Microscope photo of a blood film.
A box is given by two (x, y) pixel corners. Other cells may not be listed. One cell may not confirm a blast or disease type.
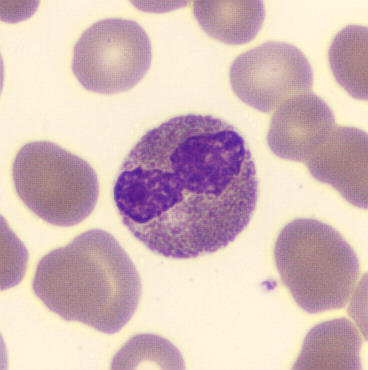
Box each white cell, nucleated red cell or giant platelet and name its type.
Eosinophil: (111, 110)-(262, 262)